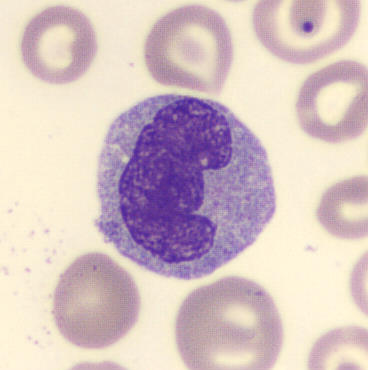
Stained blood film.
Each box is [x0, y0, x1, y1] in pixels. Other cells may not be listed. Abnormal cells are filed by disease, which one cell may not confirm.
Monocyte: [92, 89, 280, 283]